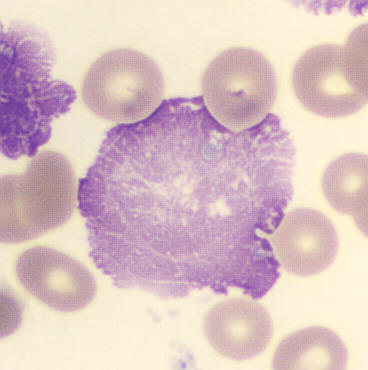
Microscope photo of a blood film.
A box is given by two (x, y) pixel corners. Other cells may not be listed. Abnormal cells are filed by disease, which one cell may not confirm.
Lysed cell: (78, 90)-(294, 300)